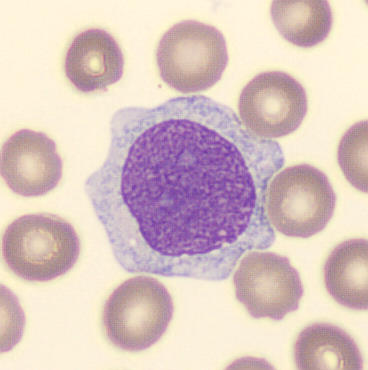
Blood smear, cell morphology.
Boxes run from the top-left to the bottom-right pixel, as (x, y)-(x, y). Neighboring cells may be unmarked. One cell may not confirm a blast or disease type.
Monoblast: (87, 91)-(282, 282)